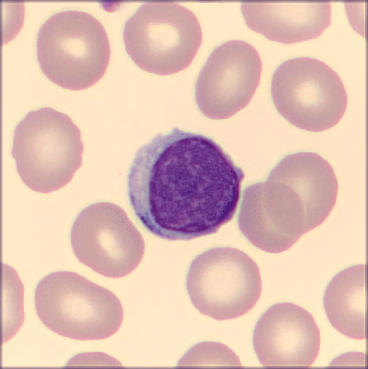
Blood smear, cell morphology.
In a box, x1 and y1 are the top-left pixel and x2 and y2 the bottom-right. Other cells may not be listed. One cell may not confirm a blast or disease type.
Lymphocyte: x1=127 y1=127 x2=243 y2=241